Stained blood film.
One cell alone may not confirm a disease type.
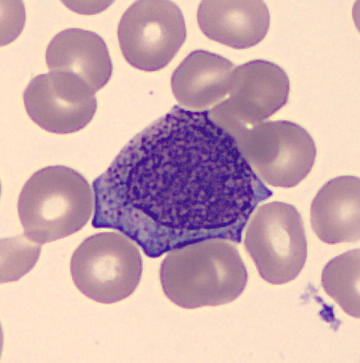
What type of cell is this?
Myelocyte.